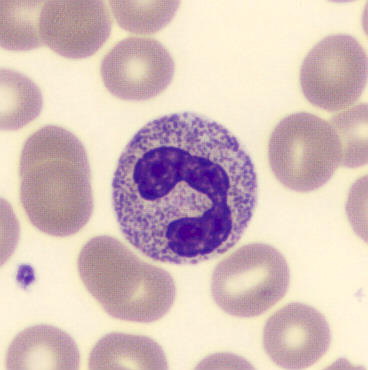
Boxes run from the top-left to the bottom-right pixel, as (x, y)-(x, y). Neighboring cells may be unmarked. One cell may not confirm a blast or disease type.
Stained blood film.
Neutrophil: (109, 109)-(260, 268)